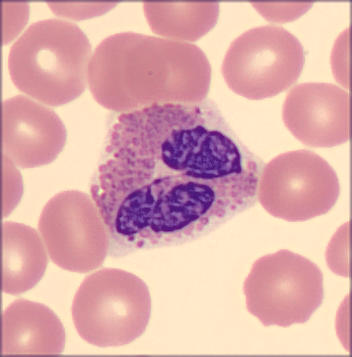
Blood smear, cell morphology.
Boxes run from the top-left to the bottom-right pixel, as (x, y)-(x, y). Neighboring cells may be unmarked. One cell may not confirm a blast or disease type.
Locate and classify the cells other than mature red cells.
Eosinophil: (92, 98)-(259, 253)